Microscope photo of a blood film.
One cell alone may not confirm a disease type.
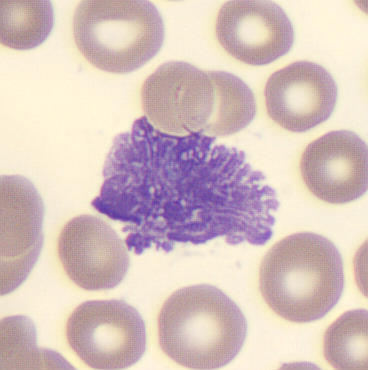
The cell is a lysed cell.